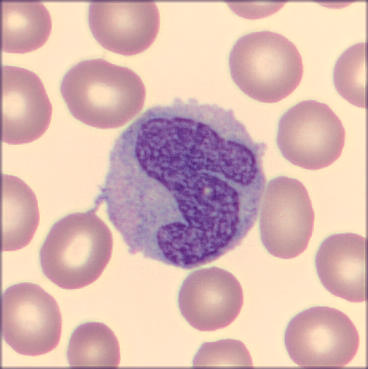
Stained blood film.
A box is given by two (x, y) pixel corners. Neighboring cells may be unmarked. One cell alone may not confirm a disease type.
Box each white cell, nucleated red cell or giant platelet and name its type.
Monocyte: (100, 100)-(265, 271)